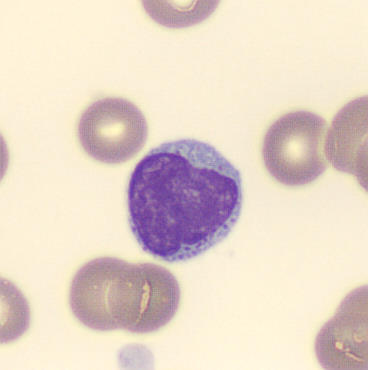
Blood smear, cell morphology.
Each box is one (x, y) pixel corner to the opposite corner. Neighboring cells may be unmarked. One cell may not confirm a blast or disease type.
(125, 134) to (246, 265): large granular lymphocyte